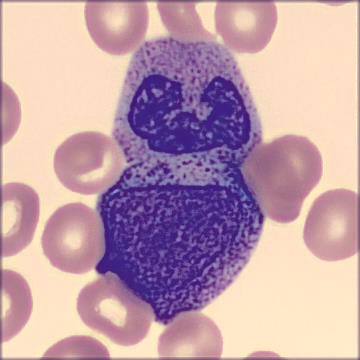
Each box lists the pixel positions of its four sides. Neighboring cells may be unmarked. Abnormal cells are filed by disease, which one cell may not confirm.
Stained blood film.
Promyelocyte: left=97, top=149, right=266, bottom=360